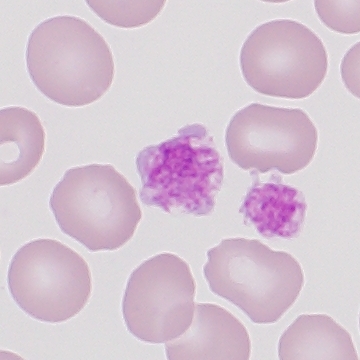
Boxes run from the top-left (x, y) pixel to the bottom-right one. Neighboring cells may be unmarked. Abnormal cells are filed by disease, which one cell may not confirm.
Peripheral blood smear.
(135, 120) to (225, 218): giant platelet